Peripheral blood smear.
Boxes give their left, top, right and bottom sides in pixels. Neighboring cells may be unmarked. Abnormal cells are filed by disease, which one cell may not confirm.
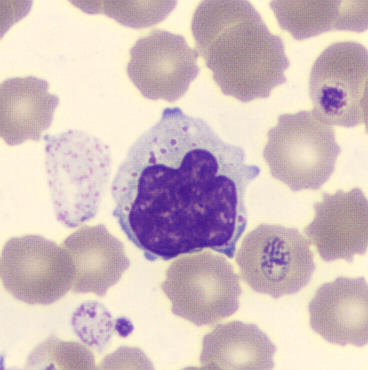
left=109, top=105, right=254, bottom=262: large granular lymphocyte